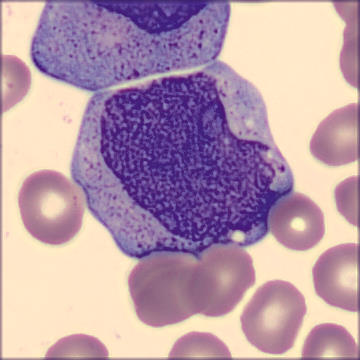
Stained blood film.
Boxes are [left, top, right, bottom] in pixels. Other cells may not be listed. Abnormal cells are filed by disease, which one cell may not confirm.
[73, 62, 290, 258]: acute promyelocytic leukemia (AML-M3) cell